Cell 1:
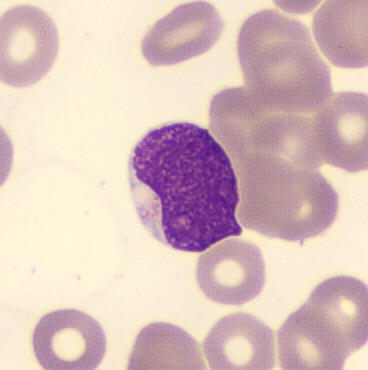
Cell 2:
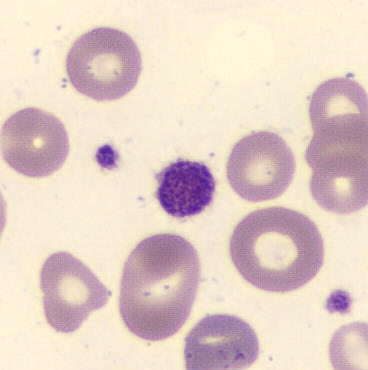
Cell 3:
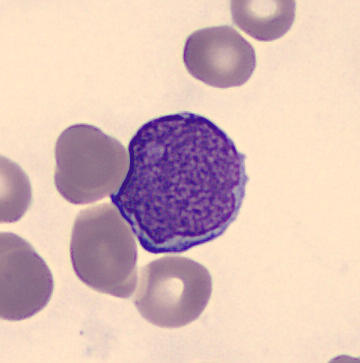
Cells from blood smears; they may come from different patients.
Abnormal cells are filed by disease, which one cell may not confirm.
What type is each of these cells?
Cell 1: myeloblast
Cell 2: giant platelet
Cell 3: lymphoblast